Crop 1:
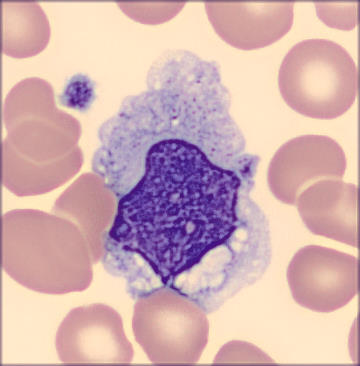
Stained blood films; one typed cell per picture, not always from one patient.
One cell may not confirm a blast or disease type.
Monocyte.
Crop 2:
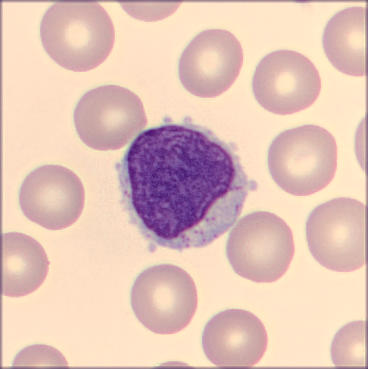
Large granular lymphocyte.
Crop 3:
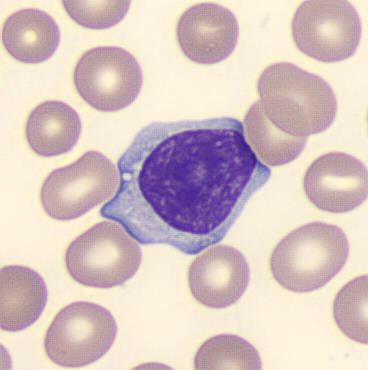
Hyperbasophilic/activated lymphocyte.
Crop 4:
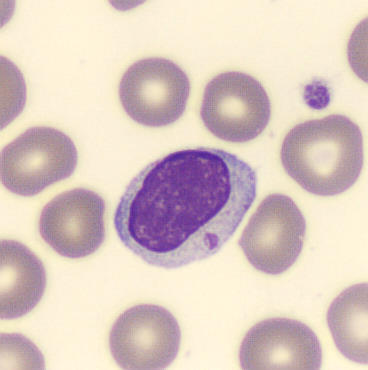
Large granular lymphocyte.